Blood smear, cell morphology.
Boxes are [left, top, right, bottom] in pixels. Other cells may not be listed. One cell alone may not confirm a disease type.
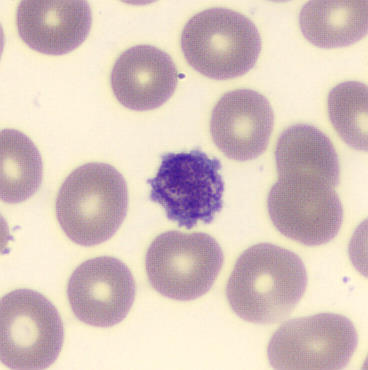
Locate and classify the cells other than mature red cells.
Giant platelet: [145, 146, 228, 228]